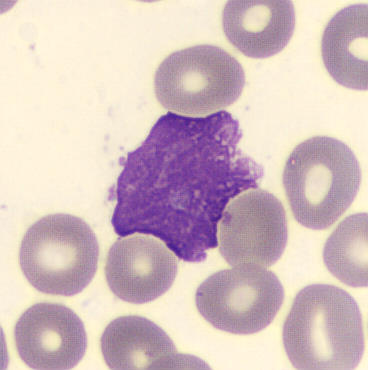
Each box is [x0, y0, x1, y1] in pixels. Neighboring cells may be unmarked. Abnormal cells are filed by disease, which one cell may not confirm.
Peripheral blood smear.
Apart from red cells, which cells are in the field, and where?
Lysed cell: [107, 109, 261, 263]